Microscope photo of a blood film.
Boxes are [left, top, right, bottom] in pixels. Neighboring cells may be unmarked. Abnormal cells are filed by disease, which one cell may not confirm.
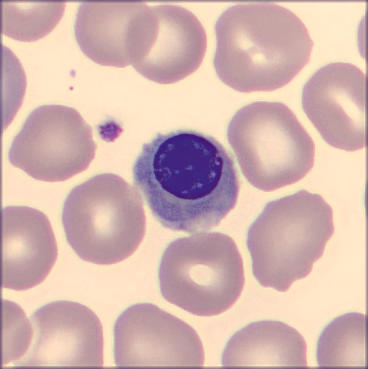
[133, 125, 239, 232]: erythroblast